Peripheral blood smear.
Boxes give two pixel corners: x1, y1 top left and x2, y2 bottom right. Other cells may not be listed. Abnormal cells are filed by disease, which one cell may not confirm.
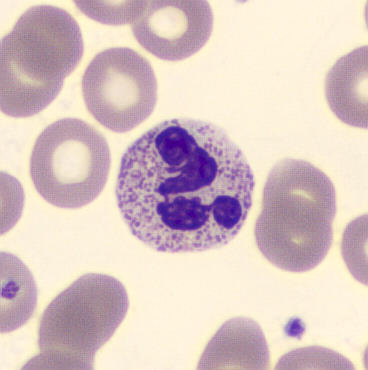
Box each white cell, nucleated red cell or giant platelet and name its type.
Neutrophil: x1=112 y1=116 x2=257 y2=256